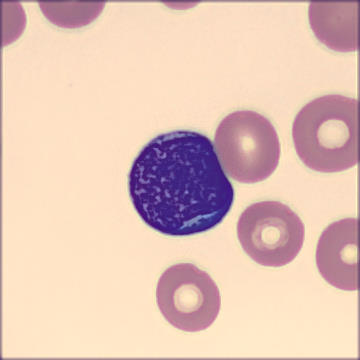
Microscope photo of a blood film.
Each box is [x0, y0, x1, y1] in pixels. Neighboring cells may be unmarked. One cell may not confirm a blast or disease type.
[126, 127, 235, 237]: lymphoblast